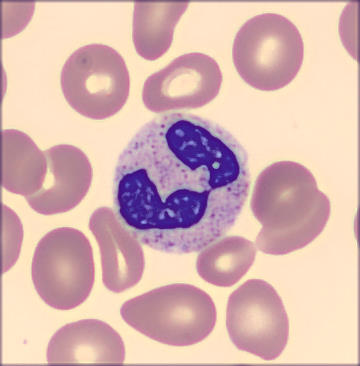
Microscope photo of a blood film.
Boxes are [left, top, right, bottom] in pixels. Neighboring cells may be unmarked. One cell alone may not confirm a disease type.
Neutrophil: [110, 112, 251, 257]